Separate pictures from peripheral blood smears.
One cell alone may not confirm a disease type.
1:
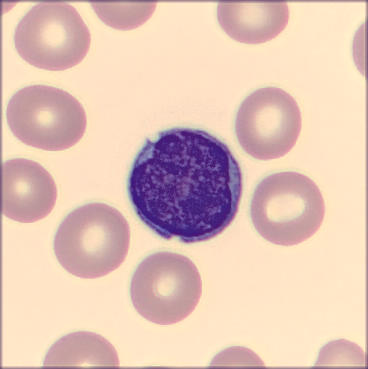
Chronic lymphocytic leukemia cell.
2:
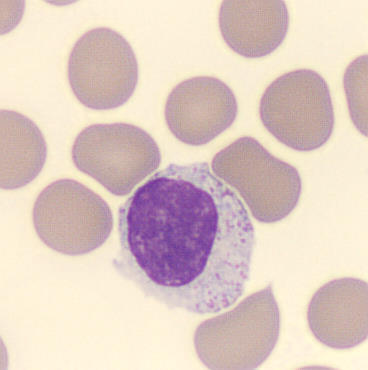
Large granular lymphocyte.
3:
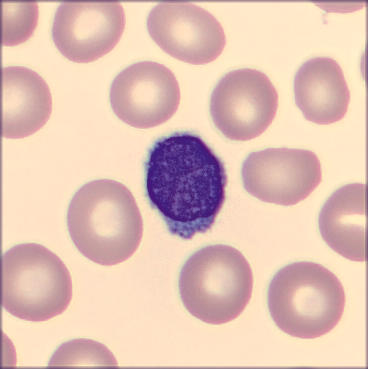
Lymphocyte.